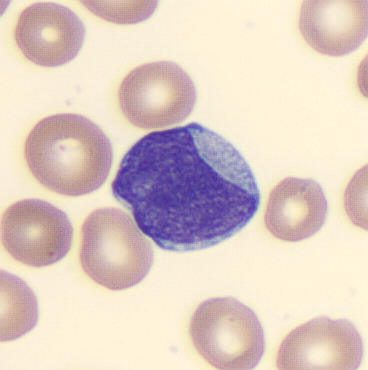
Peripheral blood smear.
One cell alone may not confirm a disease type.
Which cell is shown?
The cell is an undifferentiated blast.